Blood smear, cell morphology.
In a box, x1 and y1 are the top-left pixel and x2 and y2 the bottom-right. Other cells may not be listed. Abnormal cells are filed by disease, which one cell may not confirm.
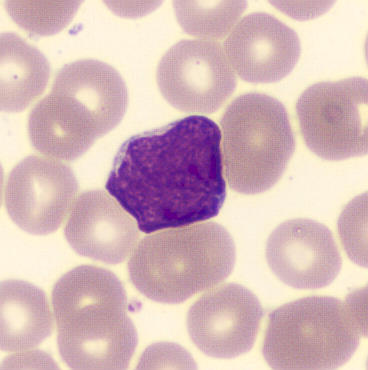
Follicular lymphoma cell: x1=108 y1=115 x2=226 y2=233